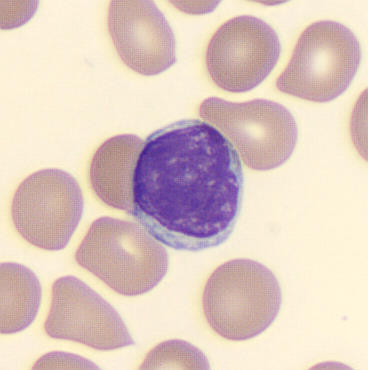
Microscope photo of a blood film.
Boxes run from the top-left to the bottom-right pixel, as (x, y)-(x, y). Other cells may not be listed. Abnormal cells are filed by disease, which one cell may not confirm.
Chronic lymphocytic leukemia cell: (128, 116)-(246, 253)